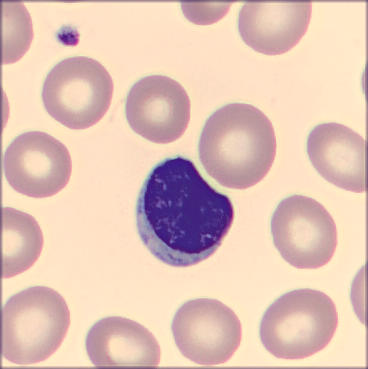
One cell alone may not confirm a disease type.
Blood smear, cell morphology.
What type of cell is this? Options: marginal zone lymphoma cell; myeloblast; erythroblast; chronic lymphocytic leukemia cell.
Chronic lymphocytic leukemia cell.